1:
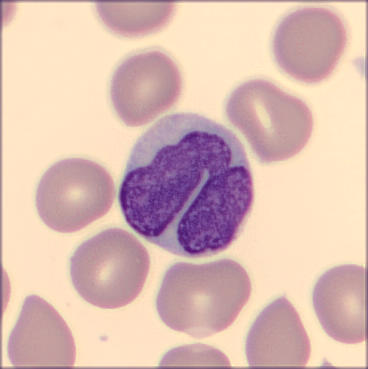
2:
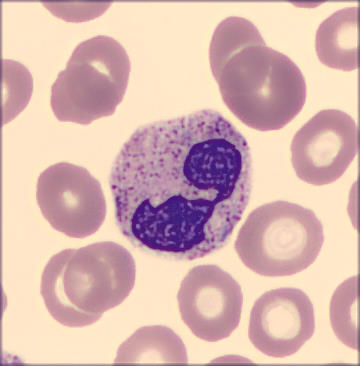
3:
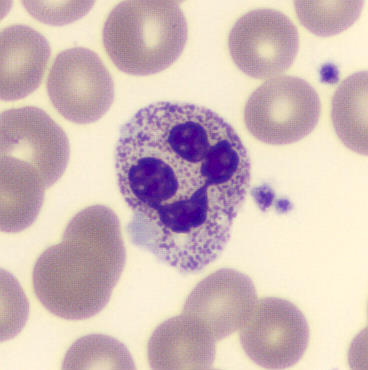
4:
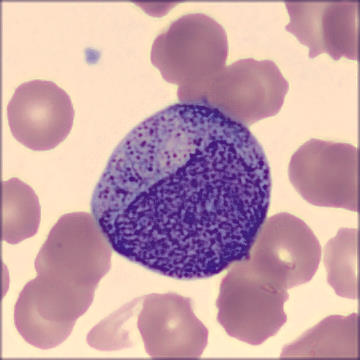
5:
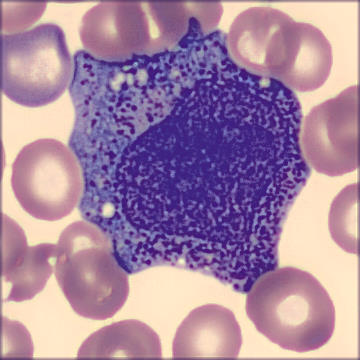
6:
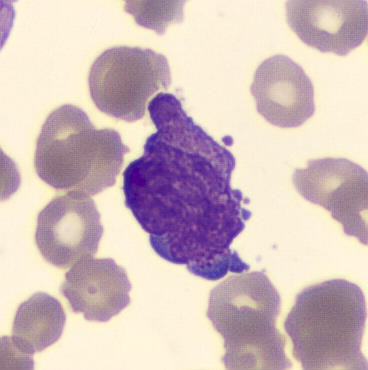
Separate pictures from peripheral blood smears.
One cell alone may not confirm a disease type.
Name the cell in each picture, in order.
1: monocyte
2: neutrophil
3: neutrophil
4: promyelocyte
5: promyelocyte
6: acute promyelocytic leukemia (AML-M3) cell